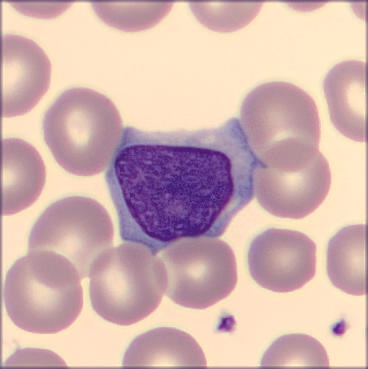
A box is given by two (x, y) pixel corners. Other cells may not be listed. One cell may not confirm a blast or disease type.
Blood smear, cell morphology.
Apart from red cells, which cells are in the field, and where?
Hyperbasophilic/activated lymphocyte: (104, 121)-(254, 257)